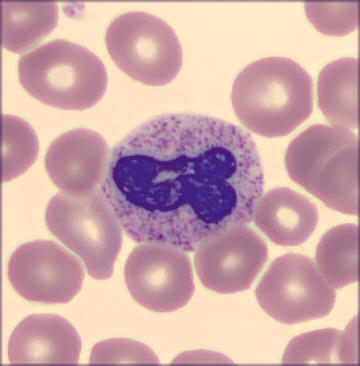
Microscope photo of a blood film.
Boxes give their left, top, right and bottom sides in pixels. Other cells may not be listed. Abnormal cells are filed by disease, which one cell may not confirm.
left=102, top=109, right=265, bottom=251: neutrophil